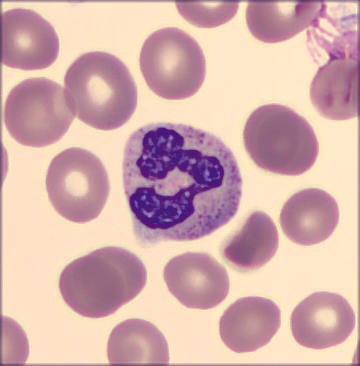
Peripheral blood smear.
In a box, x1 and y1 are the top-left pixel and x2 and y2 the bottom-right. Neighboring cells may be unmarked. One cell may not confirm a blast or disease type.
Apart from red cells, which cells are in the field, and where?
Neutrophil: x1=121 y1=119 x2=242 y2=244